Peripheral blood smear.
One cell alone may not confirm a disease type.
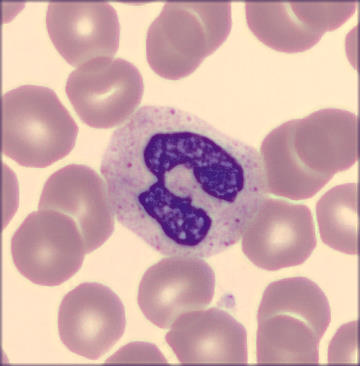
This is a neutrophil.